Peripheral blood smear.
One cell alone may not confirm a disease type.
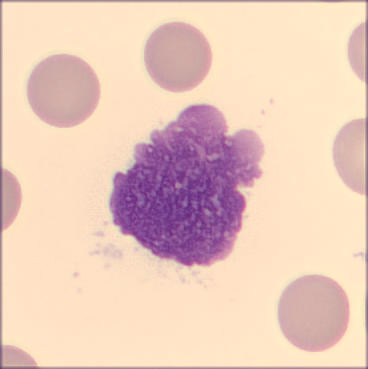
Lysed cell.